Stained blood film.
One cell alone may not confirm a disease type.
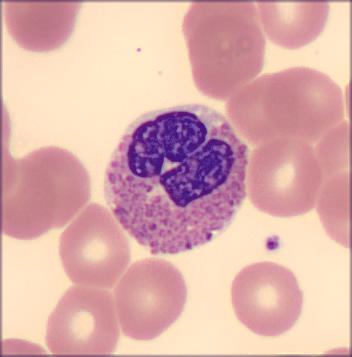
Eosinophil.